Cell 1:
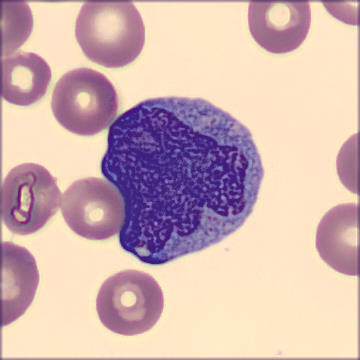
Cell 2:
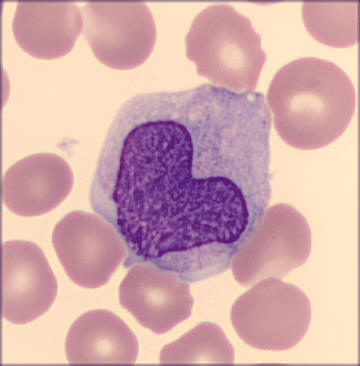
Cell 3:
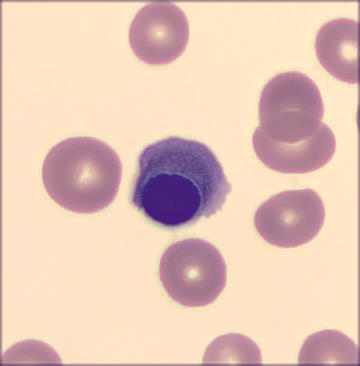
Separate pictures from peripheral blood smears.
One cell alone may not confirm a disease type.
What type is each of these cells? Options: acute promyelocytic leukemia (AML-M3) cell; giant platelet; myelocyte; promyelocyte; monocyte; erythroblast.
Cell 1: acute promyelocytic leukemia (AML-M3) cell
Cell 2: monocyte
Cell 3: erythroblast